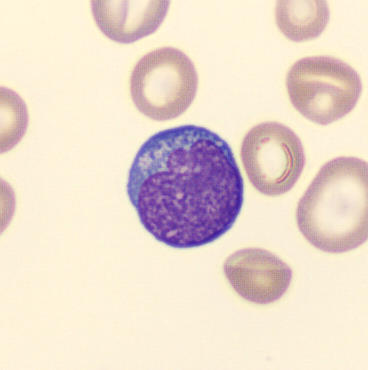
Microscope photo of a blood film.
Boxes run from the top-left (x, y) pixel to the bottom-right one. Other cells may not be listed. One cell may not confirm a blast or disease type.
(125, 121) to (248, 252): hyperbasophilic/activated lymphocyte